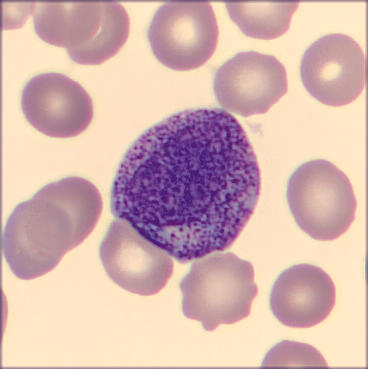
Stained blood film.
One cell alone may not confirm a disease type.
Classified as a myelocyte.